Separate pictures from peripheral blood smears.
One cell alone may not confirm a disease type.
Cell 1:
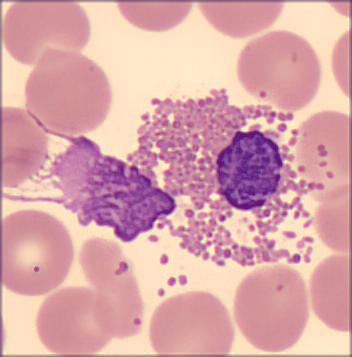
Eosinophil.
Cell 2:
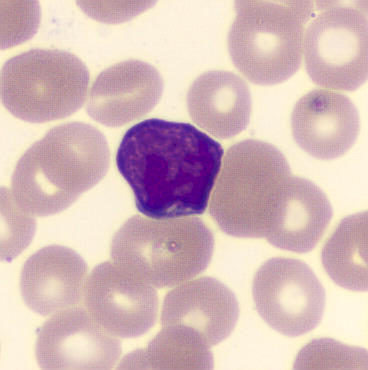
Follicular lymphoma cell.
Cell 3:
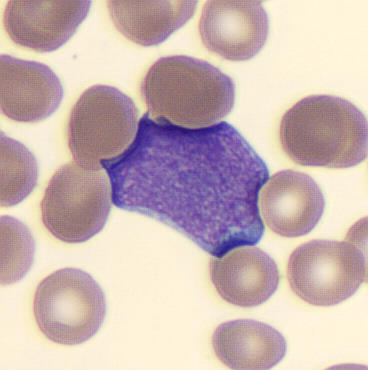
Myeloblast.